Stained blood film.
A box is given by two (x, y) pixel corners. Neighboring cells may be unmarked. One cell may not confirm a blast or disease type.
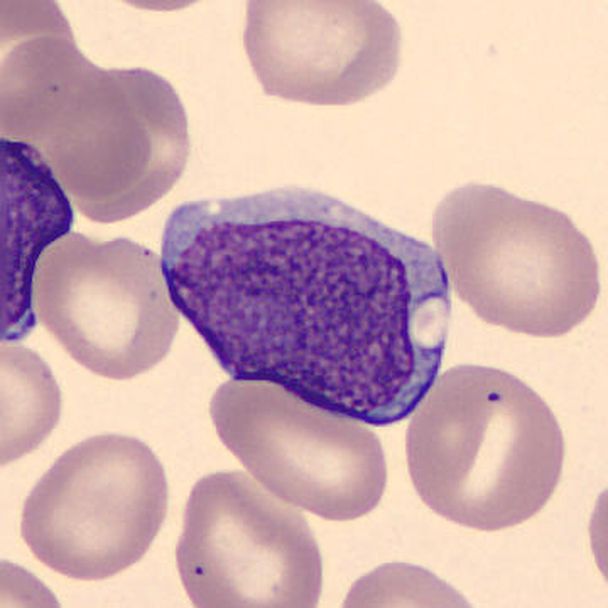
(158, 184)-(444, 431): myeloblast